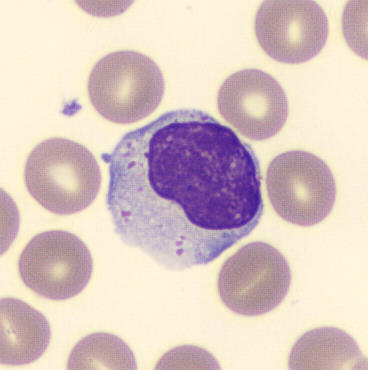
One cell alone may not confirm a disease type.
Blood smear, cell morphology.
Classified as a large granular lymphocyte.